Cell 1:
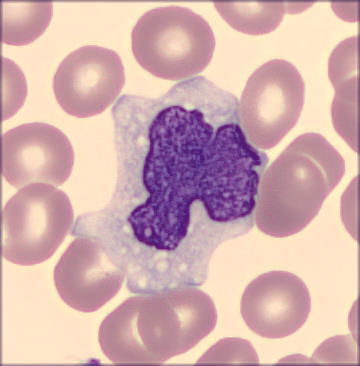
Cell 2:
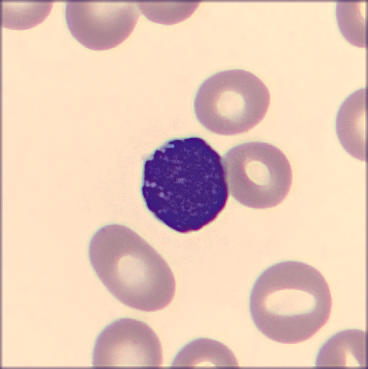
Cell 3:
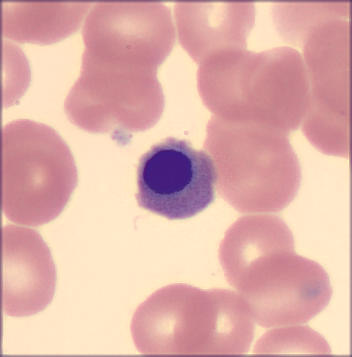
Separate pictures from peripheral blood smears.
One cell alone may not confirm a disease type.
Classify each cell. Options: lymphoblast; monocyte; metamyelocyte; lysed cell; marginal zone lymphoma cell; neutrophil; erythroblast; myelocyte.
Cell 1: monocyte
Cell 2: lymphoblast
Cell 3: erythroblast